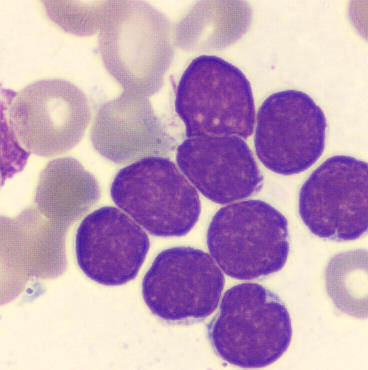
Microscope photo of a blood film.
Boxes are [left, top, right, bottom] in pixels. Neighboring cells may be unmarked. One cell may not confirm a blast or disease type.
8 cells are marked: follicular lymphoma cell (8).
Follicular lymphoma cell: [72, 206, 150, 286]
Follicular lymphoma cell: [109, 155, 200, 238]
Follicular lymphoma cell: [140, 245, 223, 325]
Follicular lymphoma cell: [173, 55, 253, 139]
Follicular lymphoma cell: [205, 282, 293, 368]
Follicular lymphoma cell: [209, 205, 286, 272]
Follicular lymphoma cell: [254, 86, 328, 175]
Follicular lymphoma cell: [296, 154, 368, 241]